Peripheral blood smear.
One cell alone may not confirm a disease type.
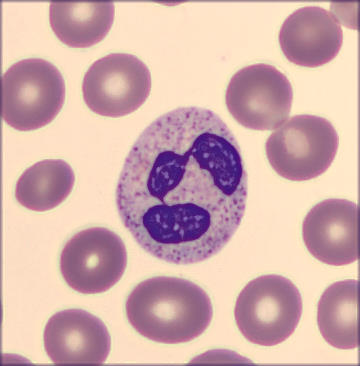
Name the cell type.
The cell is a neutrophil.